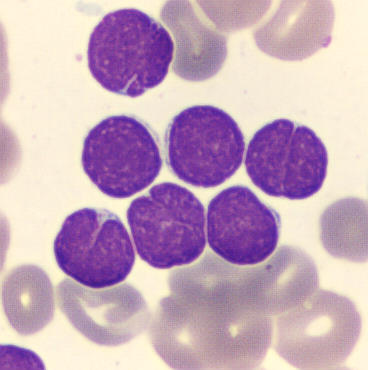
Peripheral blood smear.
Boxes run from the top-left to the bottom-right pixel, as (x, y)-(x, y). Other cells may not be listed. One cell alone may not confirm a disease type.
7 cells are marked: follicular lymphoma cell (7).
Follicular lymphoma cell: (52, 206)-(135, 288)
Follicular lymphoma cell: (77, 112)-(164, 199)
Follicular lymphoma cell: (85, 5)-(173, 98)
Follicular lymphoma cell: (132, 190)-(217, 282)
Follicular lymphoma cell: (156, 92)-(236, 184)
Follicular lymphoma cell: (200, 202)-(275, 267)
Follicular lymphoma cell: (243, 116)-(329, 199)